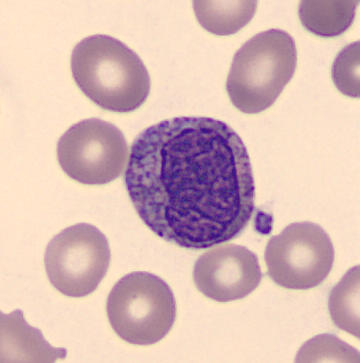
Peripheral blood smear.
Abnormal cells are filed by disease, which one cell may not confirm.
Myelocyte.